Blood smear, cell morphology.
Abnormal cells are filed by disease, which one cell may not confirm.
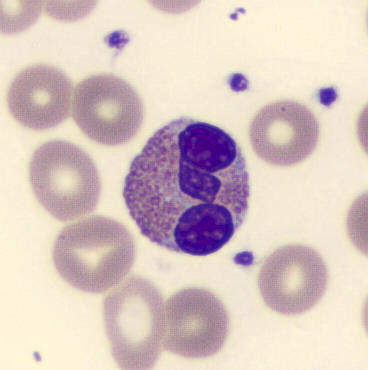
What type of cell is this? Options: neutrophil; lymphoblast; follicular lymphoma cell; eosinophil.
The cell is an eosinophil.